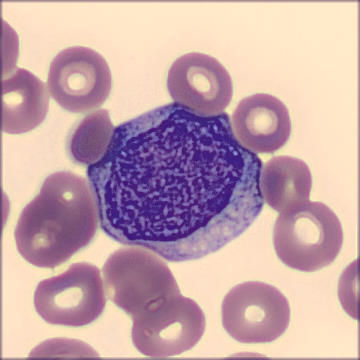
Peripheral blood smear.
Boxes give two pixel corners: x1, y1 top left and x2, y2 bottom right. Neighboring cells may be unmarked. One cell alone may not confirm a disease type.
Acute promyelocytic leukemia (AML-M3) cell: x1=85 y1=100 x2=266 y2=263